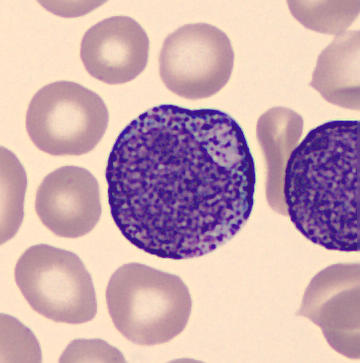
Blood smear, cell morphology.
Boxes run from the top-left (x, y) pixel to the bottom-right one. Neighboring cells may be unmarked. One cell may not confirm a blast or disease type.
Promyelocyte: (101, 102) to (256, 261)
Myeloblast: (282, 90) to (334, 253)